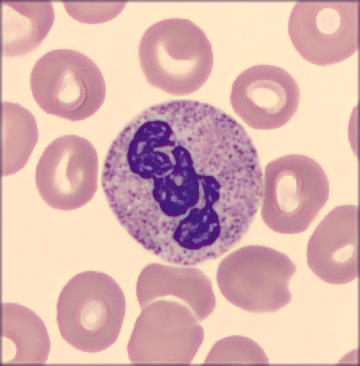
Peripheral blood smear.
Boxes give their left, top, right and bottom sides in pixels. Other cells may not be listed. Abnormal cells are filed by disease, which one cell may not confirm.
left=100, top=96, right=263, bottom=267: neutrophil